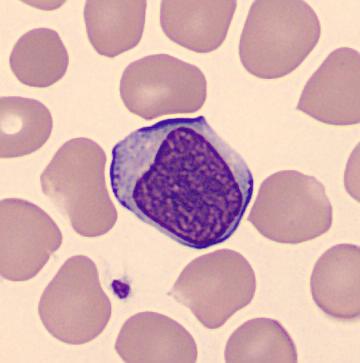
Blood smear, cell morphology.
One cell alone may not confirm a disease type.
This is a hyperbasophilic/activated lymphocyte.